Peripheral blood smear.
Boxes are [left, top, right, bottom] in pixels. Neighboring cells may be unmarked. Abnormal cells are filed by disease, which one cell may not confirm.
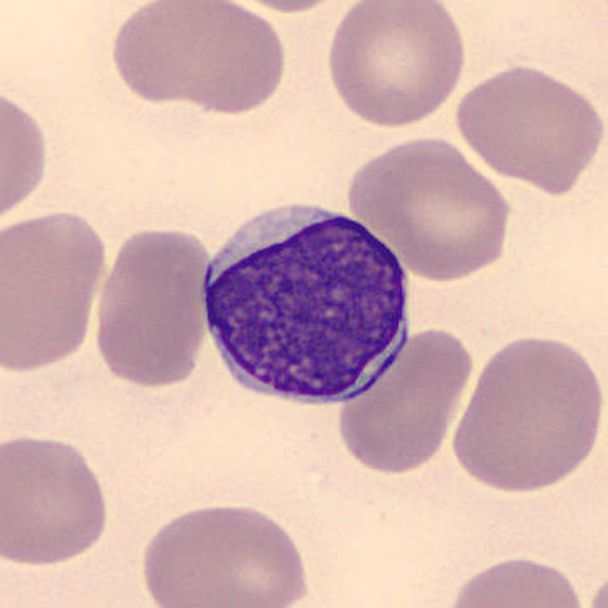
[202, 203, 410, 405]: marginal zone lymphoma cell